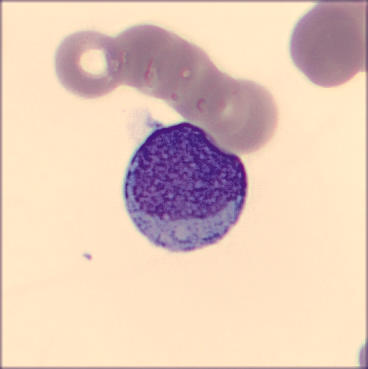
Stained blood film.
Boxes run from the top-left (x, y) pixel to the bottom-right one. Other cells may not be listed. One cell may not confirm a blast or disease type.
Myeloblast: (119, 120) to (251, 256)